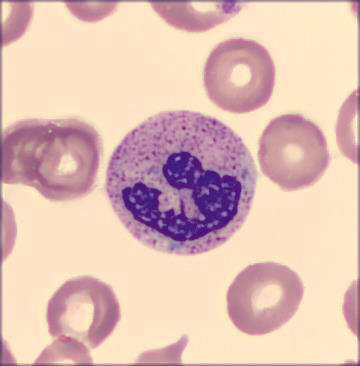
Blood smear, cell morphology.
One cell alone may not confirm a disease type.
The cell is a neutrophil.